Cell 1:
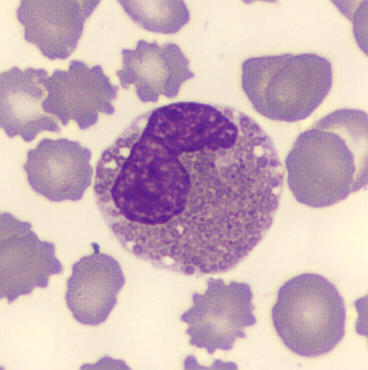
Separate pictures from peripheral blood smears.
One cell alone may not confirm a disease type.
Eosinophil.
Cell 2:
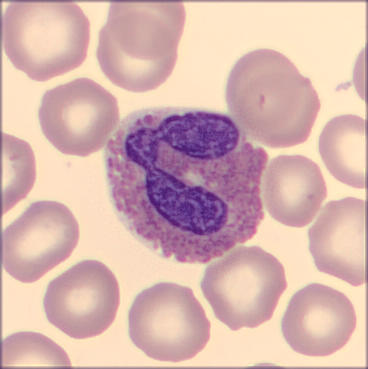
Eosinophil.
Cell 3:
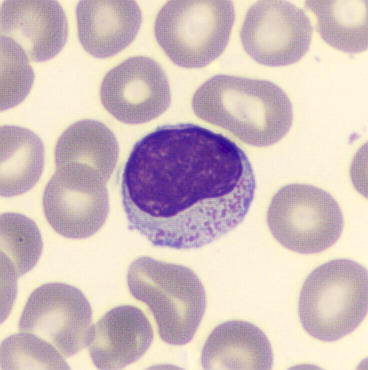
Large granular lymphocyte.
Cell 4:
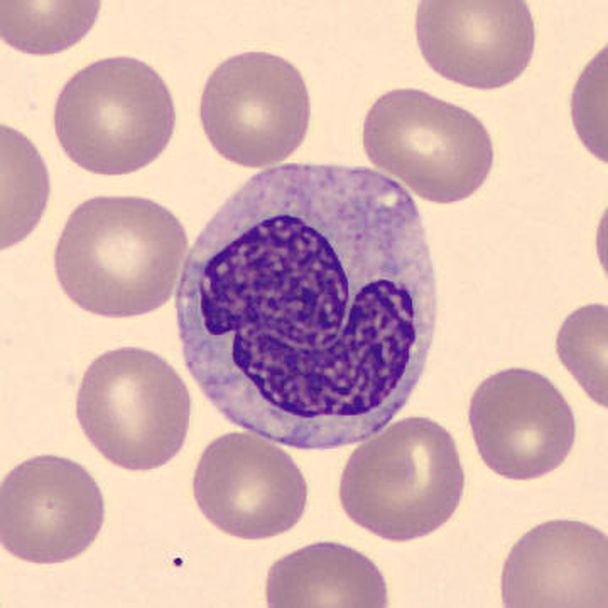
Monocyte.